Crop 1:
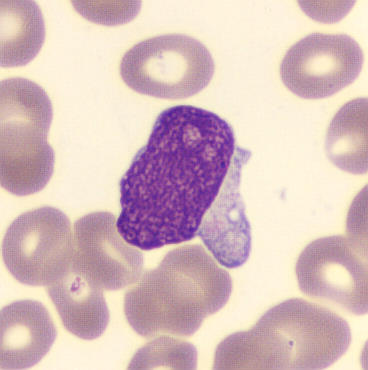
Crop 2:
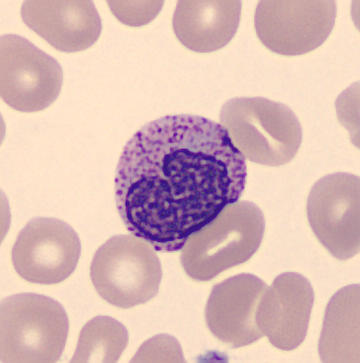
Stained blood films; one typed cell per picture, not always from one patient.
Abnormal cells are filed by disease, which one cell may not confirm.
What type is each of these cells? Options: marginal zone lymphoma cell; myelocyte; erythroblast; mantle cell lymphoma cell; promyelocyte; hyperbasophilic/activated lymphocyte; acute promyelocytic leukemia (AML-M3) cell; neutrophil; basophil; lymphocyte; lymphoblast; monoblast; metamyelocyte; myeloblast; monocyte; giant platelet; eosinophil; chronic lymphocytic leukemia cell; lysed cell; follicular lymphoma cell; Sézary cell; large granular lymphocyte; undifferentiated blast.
Crop 1: monoblast
Crop 2: metamyelocyte